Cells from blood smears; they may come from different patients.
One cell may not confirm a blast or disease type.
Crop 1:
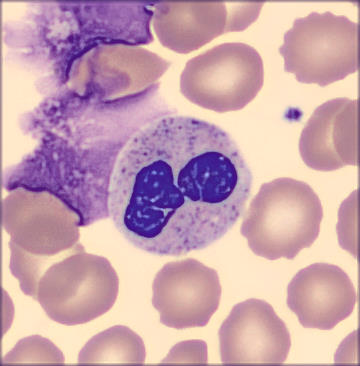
Neutrophil.
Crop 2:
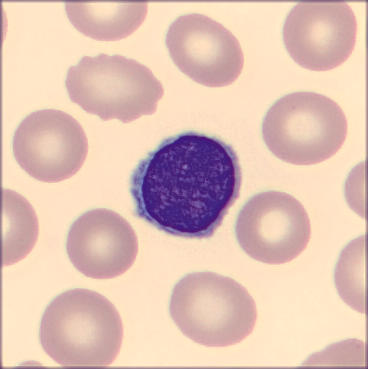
Chronic lymphocytic leukemia cell.
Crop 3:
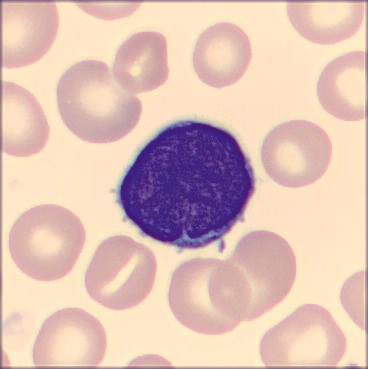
Sézary cell.